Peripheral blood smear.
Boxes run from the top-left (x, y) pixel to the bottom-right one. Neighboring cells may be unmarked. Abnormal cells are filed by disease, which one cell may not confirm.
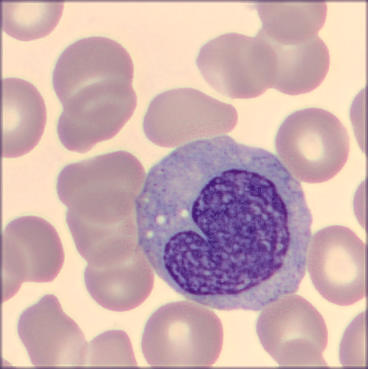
Monocyte: (133, 135) to (313, 313)